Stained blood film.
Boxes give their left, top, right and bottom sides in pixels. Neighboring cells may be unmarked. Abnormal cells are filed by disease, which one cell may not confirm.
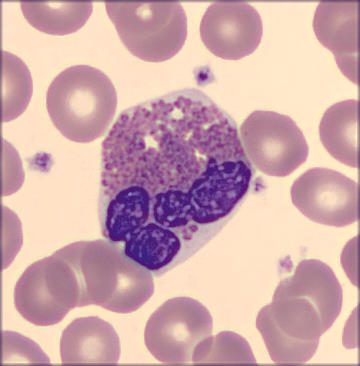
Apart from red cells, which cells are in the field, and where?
Eosinophil: left=96, top=86, right=253, bottom=278